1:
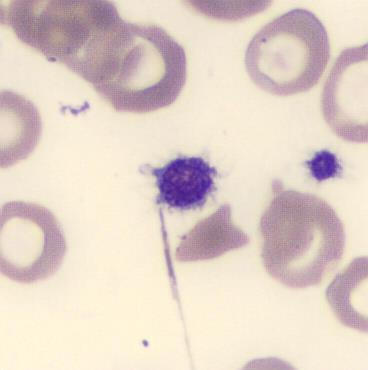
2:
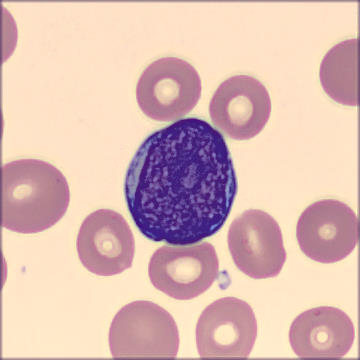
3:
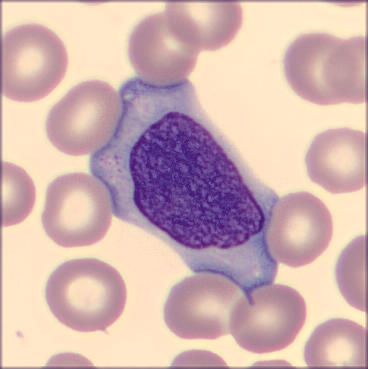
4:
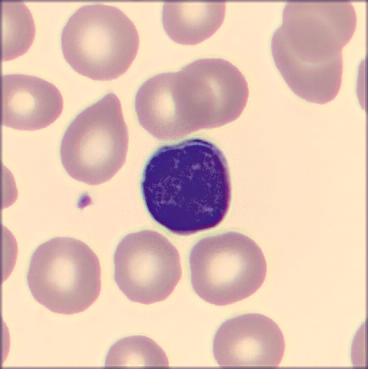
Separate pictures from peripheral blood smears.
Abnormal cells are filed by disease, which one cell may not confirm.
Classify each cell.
1: giant platelet
2: lymphoblast
3: hyperbasophilic/activated lymphocyte
4: chronic lymphocytic leukemia cell